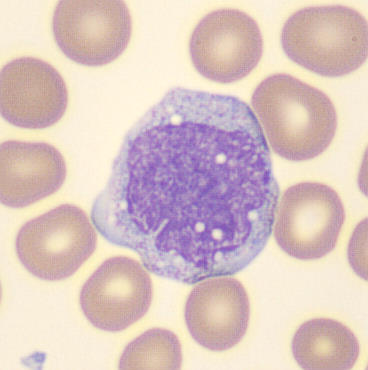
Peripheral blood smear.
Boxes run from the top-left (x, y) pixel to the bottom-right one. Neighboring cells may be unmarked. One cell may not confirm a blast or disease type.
(91, 80) to (284, 286): monocyte